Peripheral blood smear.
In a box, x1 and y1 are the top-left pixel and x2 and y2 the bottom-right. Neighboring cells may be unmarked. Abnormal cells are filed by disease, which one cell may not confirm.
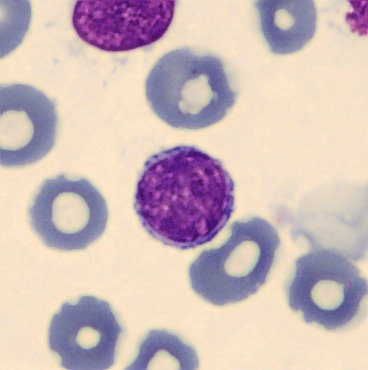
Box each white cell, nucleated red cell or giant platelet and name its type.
Chronic lymphocytic leukemia cell: x1=68 y1=0 x2=182 y2=54
Chronic lymphocytic leukemia cell: x1=133 y1=142 x2=238 y2=250